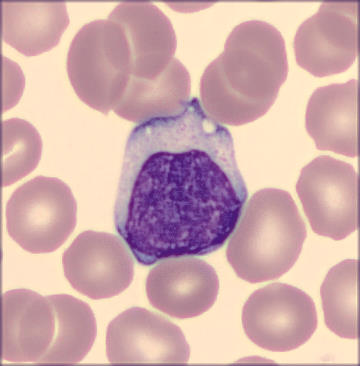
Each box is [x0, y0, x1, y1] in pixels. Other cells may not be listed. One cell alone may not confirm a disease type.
Stained blood film.
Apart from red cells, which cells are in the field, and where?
Hyperbasophilic/activated lymphocyte: [112, 98, 248, 266]